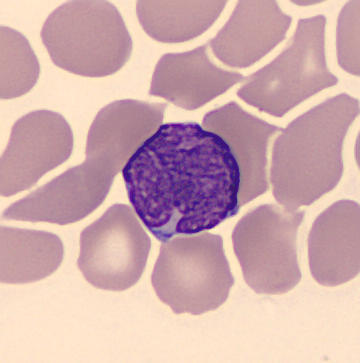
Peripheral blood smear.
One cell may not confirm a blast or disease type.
Classified as a follicular lymphoma cell.